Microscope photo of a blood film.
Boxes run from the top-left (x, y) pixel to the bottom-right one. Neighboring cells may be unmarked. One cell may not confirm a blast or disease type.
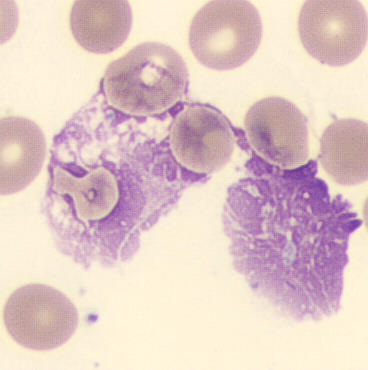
(42, 58) to (188, 274): lysed cell
(219, 153) to (360, 326): lysed cell